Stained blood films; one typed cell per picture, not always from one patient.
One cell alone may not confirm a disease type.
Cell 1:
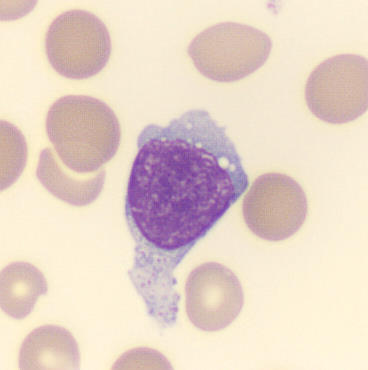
Large granular lymphocyte.
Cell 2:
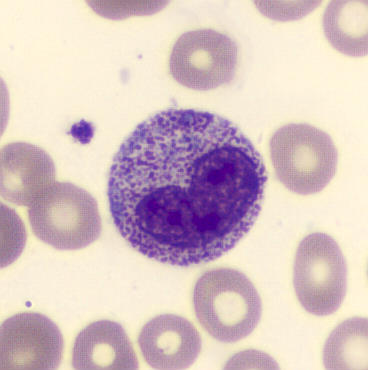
Metamyelocyte.